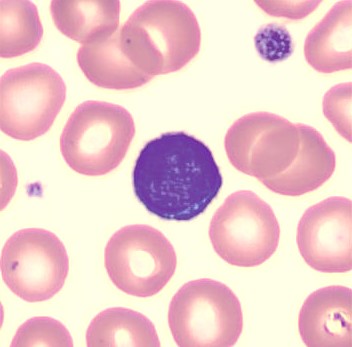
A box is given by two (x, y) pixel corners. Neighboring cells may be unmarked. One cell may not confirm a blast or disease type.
Stained blood film.
Lymphocyte: (131, 128)-(223, 222)